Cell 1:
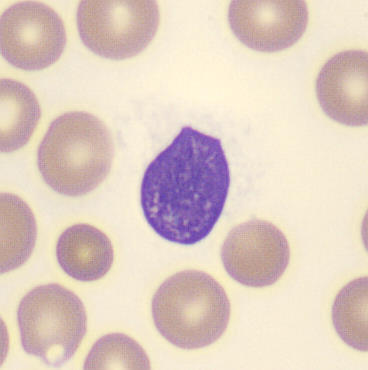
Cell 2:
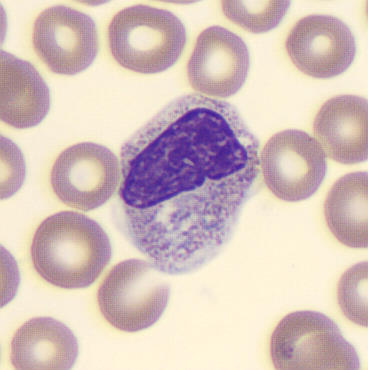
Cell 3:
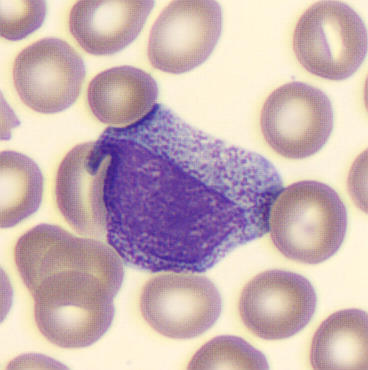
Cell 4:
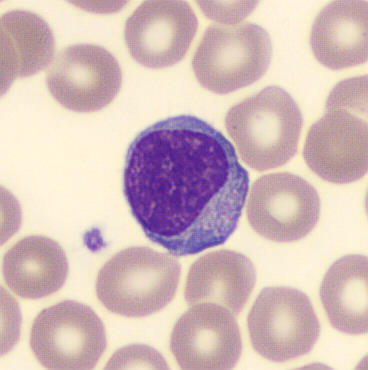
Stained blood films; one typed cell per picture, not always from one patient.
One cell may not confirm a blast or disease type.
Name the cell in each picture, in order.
Cell 1: lysed cell
Cell 2: metamyelocyte
Cell 3: promyelocyte
Cell 4: hyperbasophilic/activated lymphocyte